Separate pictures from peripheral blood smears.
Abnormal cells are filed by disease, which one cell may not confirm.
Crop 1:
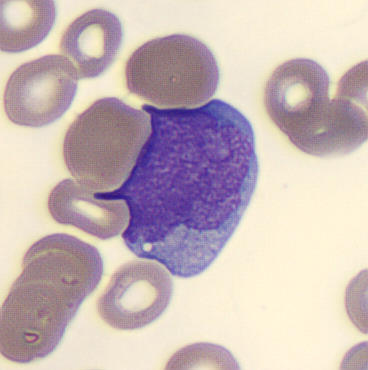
Myeloblast.
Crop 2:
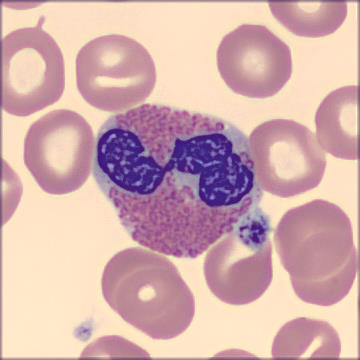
Eosinophil.
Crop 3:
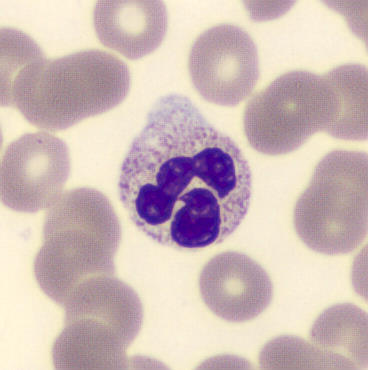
Neutrophil.